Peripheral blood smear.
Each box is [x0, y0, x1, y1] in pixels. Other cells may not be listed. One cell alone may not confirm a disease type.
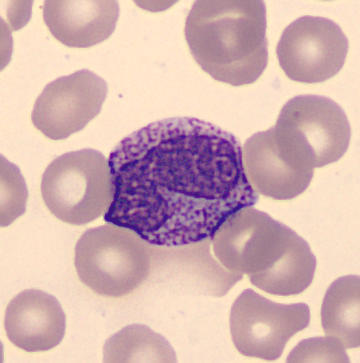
Metamyelocyte: [102, 112, 253, 249]